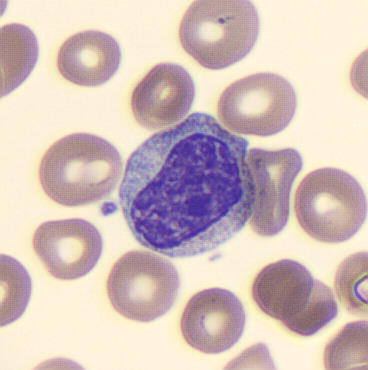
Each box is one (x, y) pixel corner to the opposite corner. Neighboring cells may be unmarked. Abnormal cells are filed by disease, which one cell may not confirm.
Microscope photo of a blood film.
(116, 109) to (262, 261): myelocyte